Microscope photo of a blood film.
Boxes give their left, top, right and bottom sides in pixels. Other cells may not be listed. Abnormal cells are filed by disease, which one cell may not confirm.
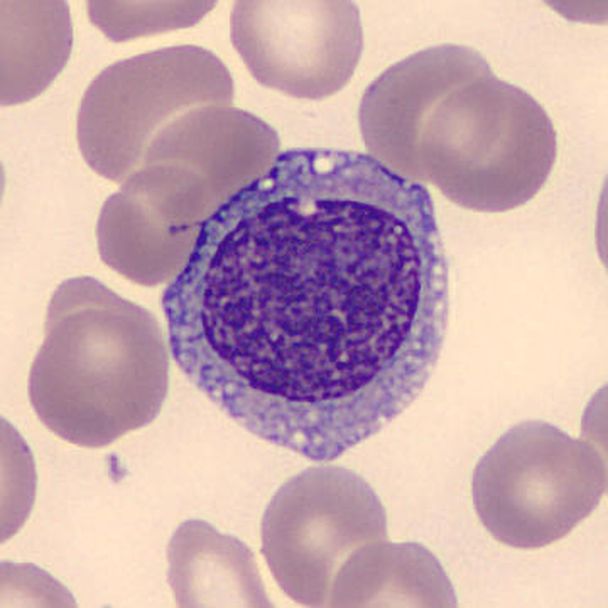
Monoblast: left=160, top=144, right=455, bottom=462